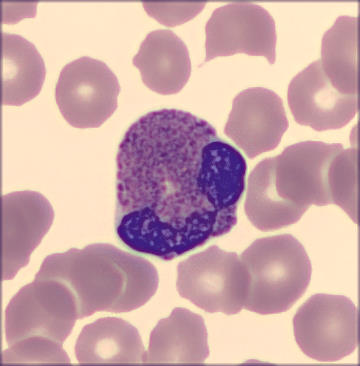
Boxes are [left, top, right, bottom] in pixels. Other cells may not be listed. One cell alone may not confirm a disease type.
Stained blood film.
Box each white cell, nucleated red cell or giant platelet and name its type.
Eosinophil: [112, 104, 244, 262]